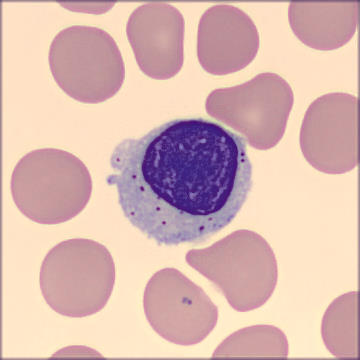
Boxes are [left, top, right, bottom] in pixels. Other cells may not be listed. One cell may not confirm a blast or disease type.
Microscope photo of a blood film.
Large granular lymphocyte: [113, 115, 254, 247]